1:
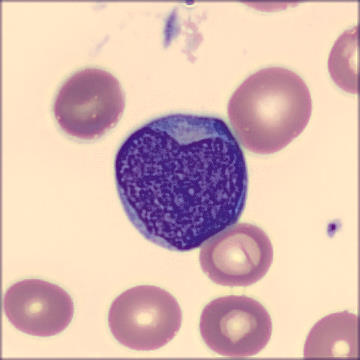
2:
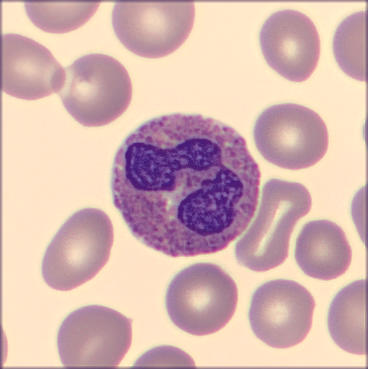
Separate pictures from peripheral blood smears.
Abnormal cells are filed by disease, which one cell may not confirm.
1: lymphoblast
2: eosinophil